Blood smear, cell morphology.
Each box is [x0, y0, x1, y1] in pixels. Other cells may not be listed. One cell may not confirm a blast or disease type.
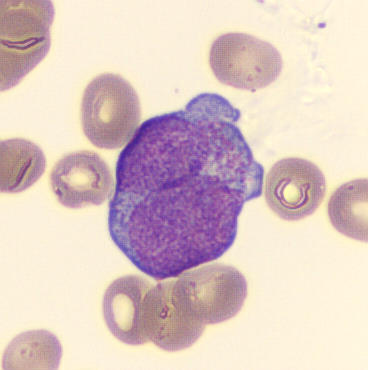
Acute promyelocytic leukemia (AML-M3) cell: [104, 91, 263, 284]